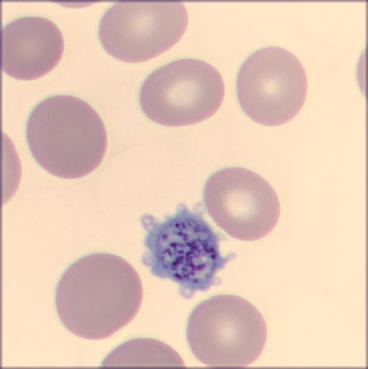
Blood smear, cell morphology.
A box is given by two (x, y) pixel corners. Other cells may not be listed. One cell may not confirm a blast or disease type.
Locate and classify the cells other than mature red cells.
Giant platelet: (139, 207)-(223, 297)